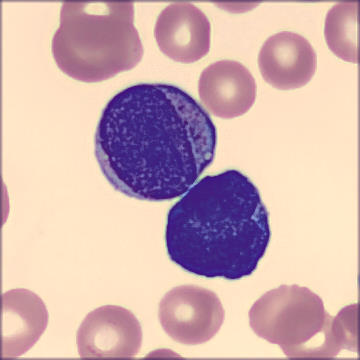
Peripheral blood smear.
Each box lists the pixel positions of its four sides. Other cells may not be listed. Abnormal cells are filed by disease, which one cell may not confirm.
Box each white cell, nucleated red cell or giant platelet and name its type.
Acute promyelocytic leukemia (AML-M3) cell: left=92, top=79, right=218, bottom=202
Acute promyelocytic leukemia (AML-M3) cell: left=164, top=168, right=272, bottom=280